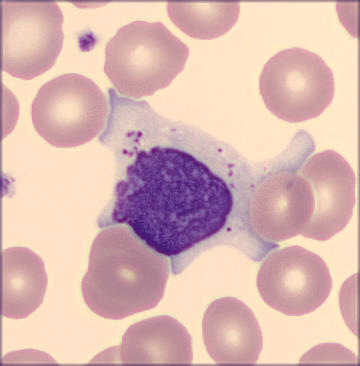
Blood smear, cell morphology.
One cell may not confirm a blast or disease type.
Large granular lymphocyte.